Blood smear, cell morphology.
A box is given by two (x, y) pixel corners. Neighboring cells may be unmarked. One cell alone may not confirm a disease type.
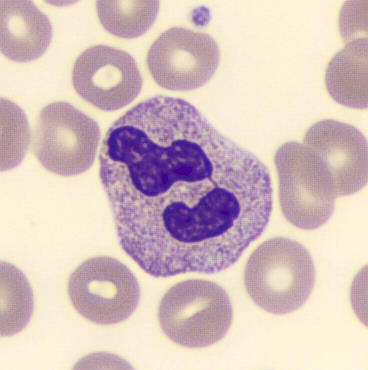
Neutrophil: (94, 92)-(275, 281)